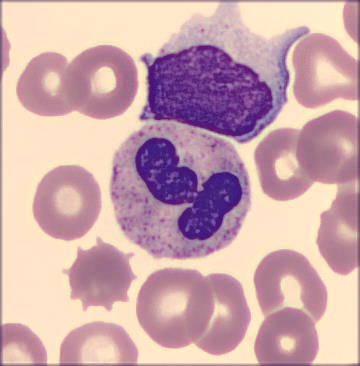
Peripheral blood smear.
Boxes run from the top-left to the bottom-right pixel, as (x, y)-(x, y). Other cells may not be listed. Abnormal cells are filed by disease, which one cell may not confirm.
(107, 119)-(251, 261): neutrophil
(137, 0)-(281, 147): hyperbasophilic/activated lymphocyte